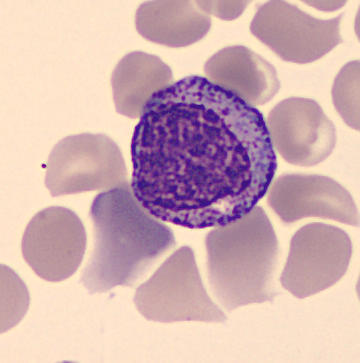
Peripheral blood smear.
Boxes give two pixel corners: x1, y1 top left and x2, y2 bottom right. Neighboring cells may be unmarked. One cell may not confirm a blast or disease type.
Myelocyte: x1=127 y1=74 x2=276 y2=229